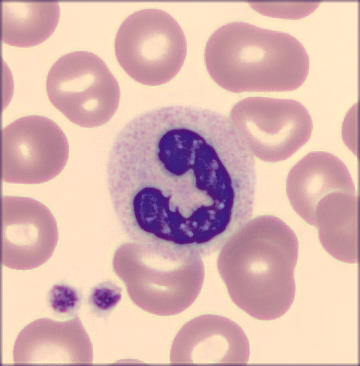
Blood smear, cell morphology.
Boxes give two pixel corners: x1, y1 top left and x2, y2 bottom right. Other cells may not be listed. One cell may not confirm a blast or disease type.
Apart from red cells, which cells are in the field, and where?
Neutrophil: x1=105 y1=101 x2=253 y2=261